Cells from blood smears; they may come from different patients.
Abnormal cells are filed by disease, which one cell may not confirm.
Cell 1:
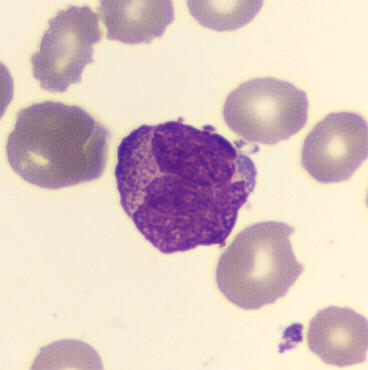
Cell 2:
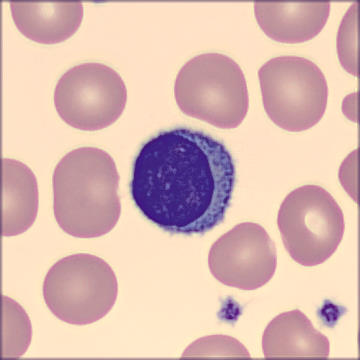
Cell 1: acute promyelocytic leukemia (AML-M3) cell
Cell 2: large granular lymphocyte